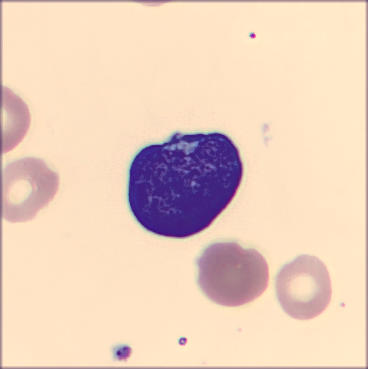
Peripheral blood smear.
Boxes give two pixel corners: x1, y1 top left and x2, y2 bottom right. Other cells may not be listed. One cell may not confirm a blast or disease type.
x1=125 y1=127 x2=244 y2=238: lymphoblast